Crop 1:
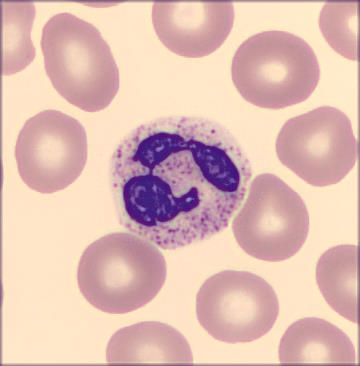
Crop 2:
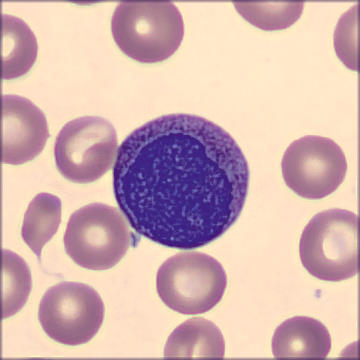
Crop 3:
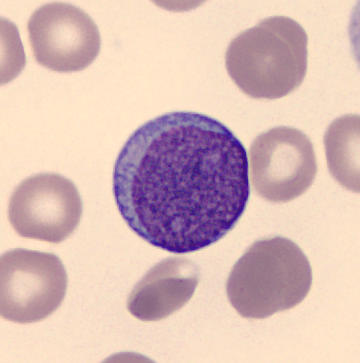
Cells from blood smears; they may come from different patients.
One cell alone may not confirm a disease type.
Crop 1: neutrophil
Crop 2: acute promyelocytic leukemia (AML-M3) cell
Crop 3: myeloblast